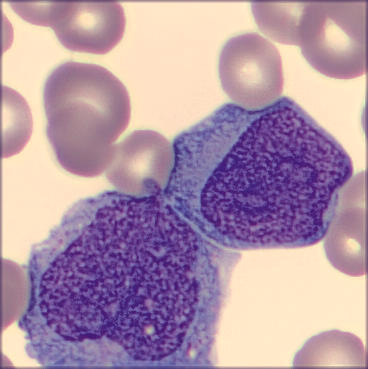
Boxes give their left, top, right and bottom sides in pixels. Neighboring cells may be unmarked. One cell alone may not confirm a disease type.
Stained blood film.
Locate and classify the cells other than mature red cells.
Monoblast: left=18, top=183, right=235, bottom=366
Monoblast: left=162, top=95, right=351, bottom=251